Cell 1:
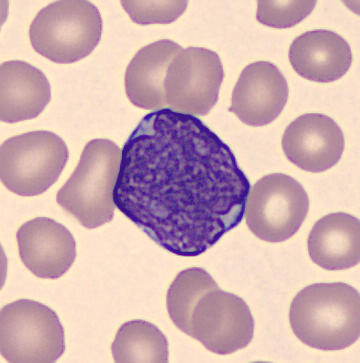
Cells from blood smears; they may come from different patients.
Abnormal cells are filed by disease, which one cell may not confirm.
Lymphoblast.
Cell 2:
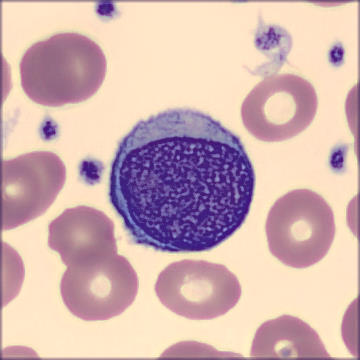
Myeloblast.
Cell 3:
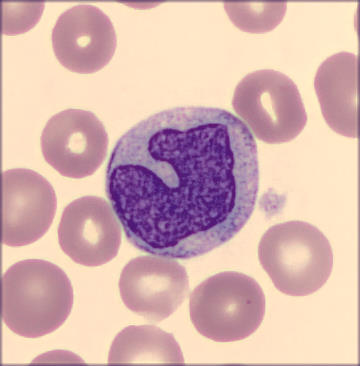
Monocyte.
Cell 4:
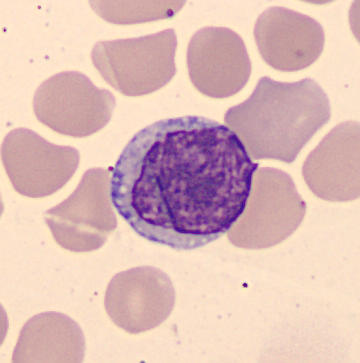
Monocyte.
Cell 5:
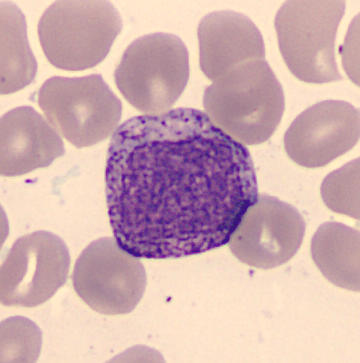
Myelocyte.
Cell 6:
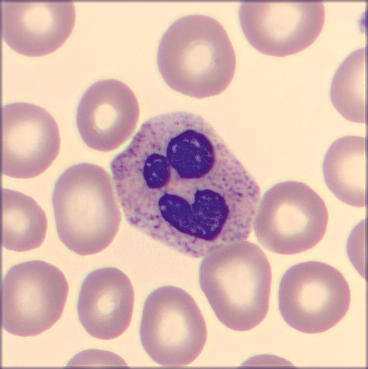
Neutrophil.